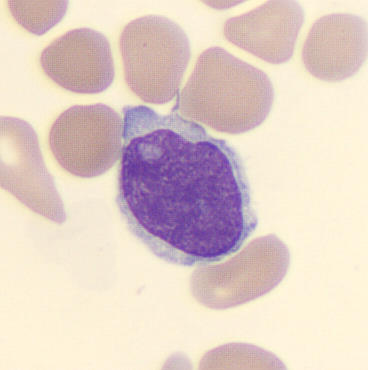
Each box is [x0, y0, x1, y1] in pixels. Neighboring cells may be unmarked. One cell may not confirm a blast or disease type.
Blood smear, cell morphology.
Mantle cell lymphoma cell: [113, 105, 259, 269]